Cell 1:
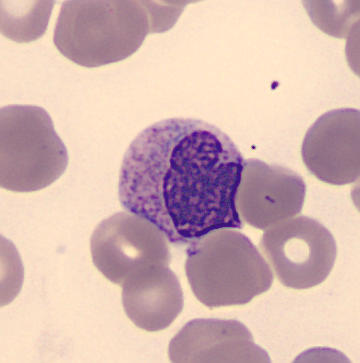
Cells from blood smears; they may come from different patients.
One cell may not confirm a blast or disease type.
Metamyelocyte.
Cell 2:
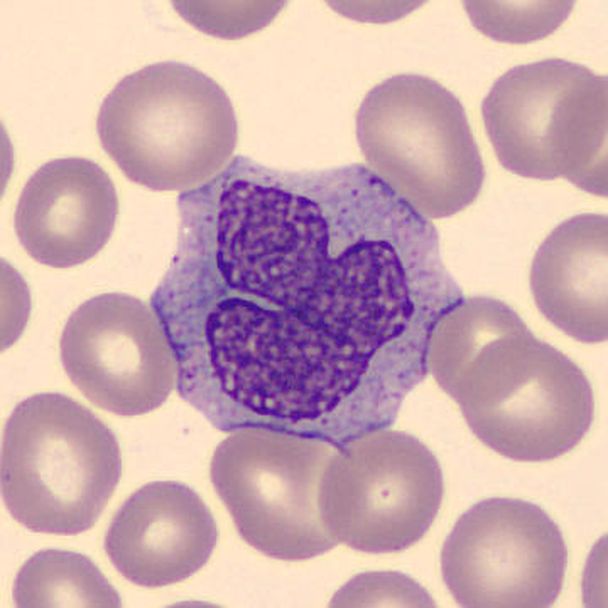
Monocyte.
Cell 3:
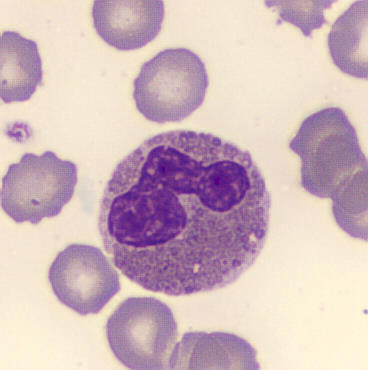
Eosinophil.